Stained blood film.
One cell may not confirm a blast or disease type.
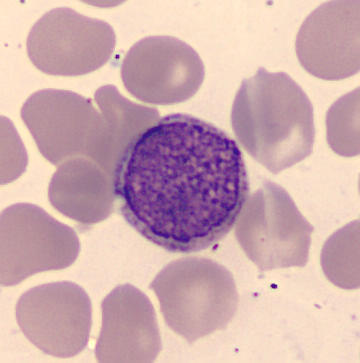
Myeloblast.